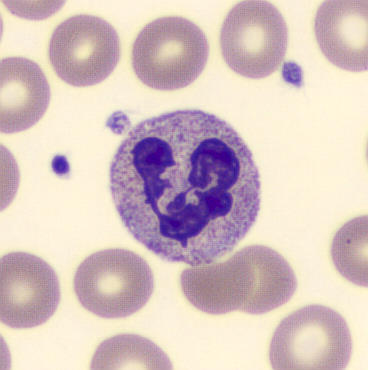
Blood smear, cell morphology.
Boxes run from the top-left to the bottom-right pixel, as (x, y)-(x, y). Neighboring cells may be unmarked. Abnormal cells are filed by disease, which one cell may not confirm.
Neutrophil: (107, 107)-(263, 267)